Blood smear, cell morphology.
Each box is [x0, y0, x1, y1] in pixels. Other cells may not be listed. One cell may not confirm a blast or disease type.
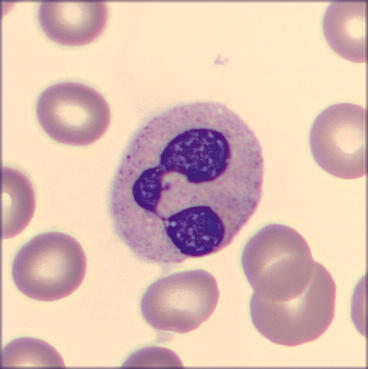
Neutrophil: [108, 99, 265, 264]